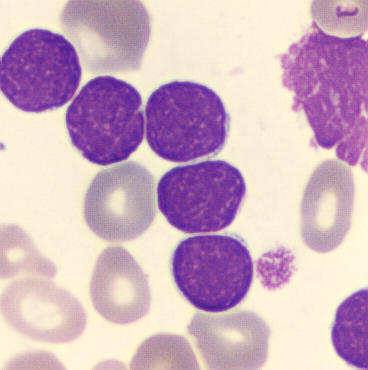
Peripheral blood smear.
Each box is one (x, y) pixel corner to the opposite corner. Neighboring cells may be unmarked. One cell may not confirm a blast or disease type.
5 cells are marked: follicular lymphoma cell (5).
Follicular lymphoma cell: (0, 26) to (83, 112)
Follicular lymphoma cell: (64, 76) to (144, 164)
Follicular lymphoma cell: (144, 79) to (230, 162)
Follicular lymphoma cell: (156, 158) to (245, 233)
Follicular lymphoma cell: (158, 239) to (260, 302)